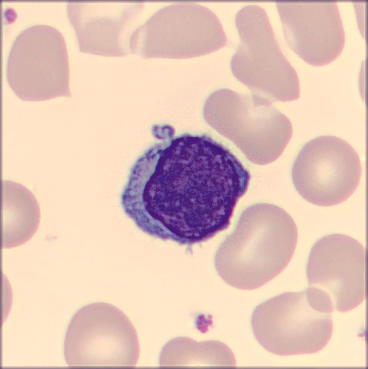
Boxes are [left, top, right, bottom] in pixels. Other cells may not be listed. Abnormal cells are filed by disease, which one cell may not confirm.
Peripheral blood smear.
[120, 131, 250, 246]: lymphocyte